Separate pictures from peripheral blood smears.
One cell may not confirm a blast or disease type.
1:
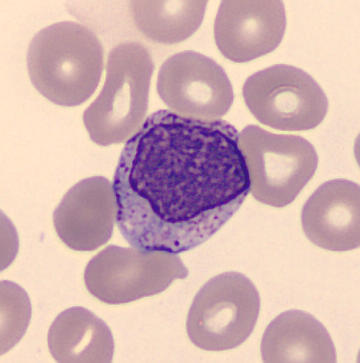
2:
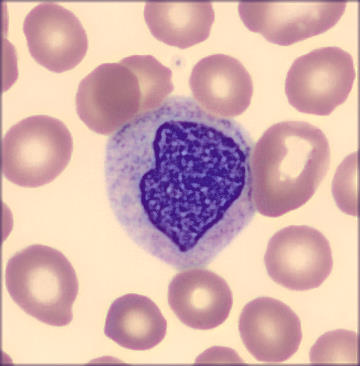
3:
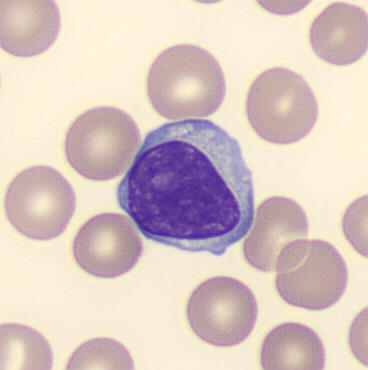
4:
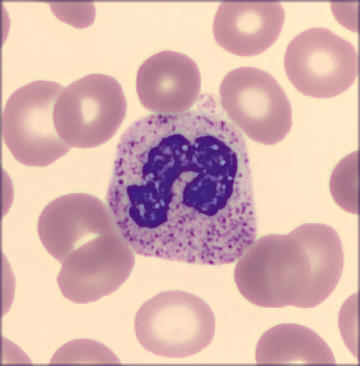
1: myelocyte
2: metamyelocyte
3: hyperbasophilic/activated lymphocyte
4: neutrophil